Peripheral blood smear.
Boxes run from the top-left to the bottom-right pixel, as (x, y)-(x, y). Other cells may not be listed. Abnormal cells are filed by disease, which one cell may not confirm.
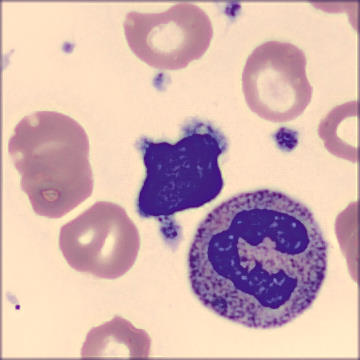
Large granular lymphocyte: (135, 116)-(228, 216)